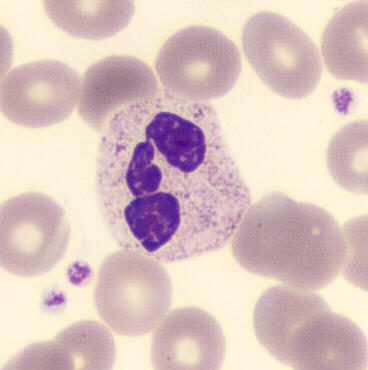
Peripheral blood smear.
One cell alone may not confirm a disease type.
The cell is a neutrophil.